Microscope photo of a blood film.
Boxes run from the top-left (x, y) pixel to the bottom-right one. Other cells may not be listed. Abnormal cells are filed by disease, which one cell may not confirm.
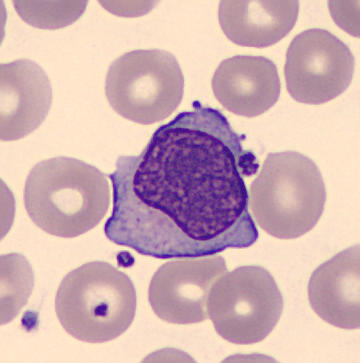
Hyperbasophilic/activated lymphocyte: (104, 106) to (259, 258)